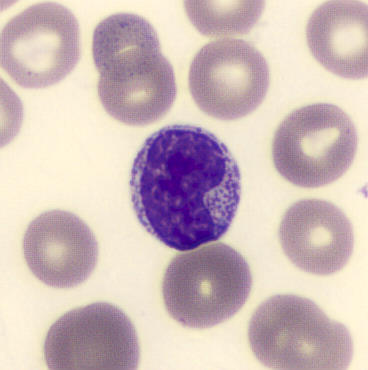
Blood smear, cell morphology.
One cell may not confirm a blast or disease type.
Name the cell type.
The cell is a metamyelocyte.